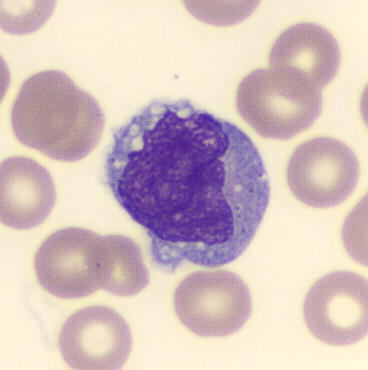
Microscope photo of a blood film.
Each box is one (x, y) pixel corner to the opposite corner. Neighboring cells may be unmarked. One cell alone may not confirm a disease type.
Monocyte: (100, 94) to (275, 274)